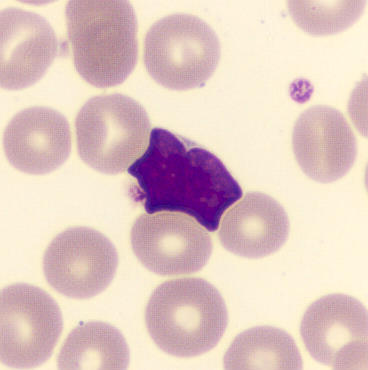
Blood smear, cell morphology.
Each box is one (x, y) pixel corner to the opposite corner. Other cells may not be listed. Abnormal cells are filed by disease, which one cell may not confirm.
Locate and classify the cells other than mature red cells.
Follicular lymphoma cell: (126, 125) to (242, 230)